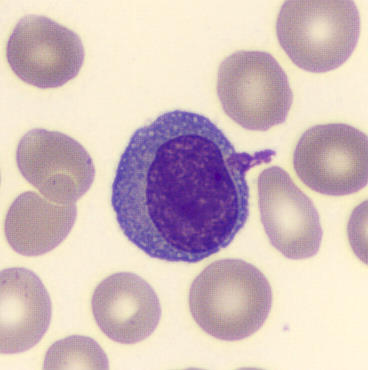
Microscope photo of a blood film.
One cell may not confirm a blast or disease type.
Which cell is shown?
Hyperbasophilic/activated lymphocyte.